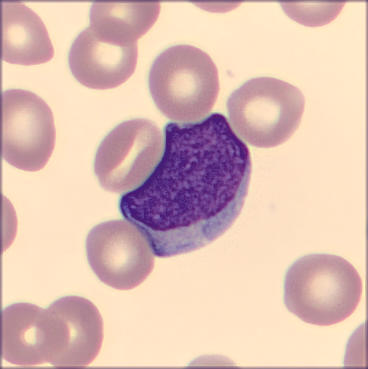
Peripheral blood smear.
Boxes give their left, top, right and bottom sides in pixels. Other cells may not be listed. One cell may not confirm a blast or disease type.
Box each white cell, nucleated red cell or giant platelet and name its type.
Myeloblast: left=118, top=109, right=255, bottom=258